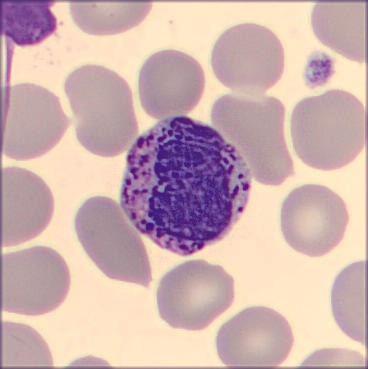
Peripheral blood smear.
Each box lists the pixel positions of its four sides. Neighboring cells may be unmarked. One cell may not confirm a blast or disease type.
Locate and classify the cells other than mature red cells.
Basophil: left=118, top=115, right=252, bottom=258